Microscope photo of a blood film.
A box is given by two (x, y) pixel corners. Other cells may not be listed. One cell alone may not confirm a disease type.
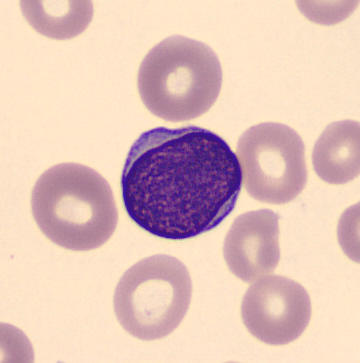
(118, 123)-(243, 241): lymphoblast